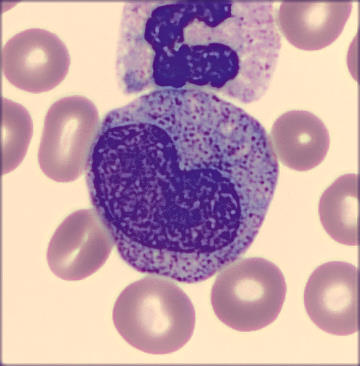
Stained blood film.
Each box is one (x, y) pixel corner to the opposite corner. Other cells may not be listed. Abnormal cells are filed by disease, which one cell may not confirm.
Metamyelocyte: (84, 80) to (280, 285)
Metamyelocyte: (114, 0) to (281, 112)